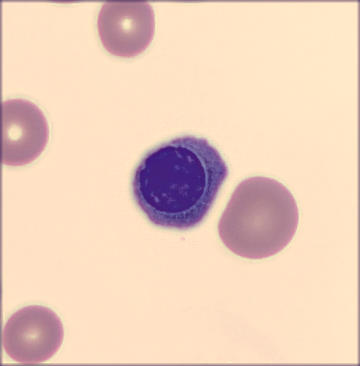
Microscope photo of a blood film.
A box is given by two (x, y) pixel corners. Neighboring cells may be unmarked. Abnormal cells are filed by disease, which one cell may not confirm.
(130, 132)-(228, 231): erythroblast